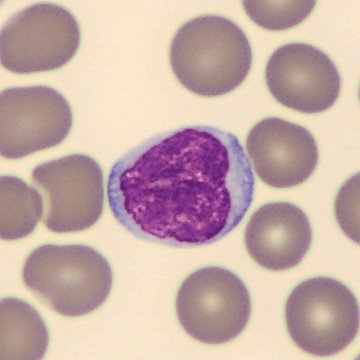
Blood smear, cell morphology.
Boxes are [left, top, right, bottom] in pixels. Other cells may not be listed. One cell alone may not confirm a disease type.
Follicular lymphoma cell: [103, 121, 255, 251]